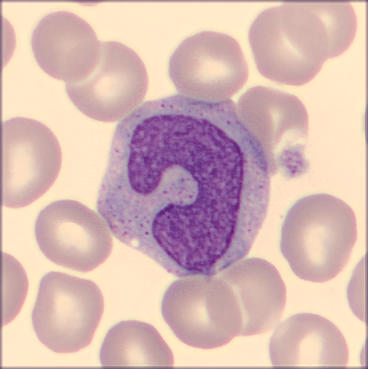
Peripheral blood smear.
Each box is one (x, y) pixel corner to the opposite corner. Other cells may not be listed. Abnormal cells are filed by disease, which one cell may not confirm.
(95, 93) to (268, 280): monocyte